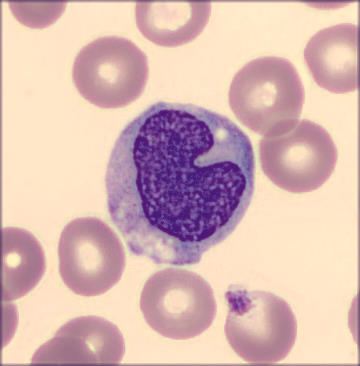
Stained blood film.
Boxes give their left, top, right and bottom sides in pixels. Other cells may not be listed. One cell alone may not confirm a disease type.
Monocyte: left=103, top=99, right=254, bottom=265